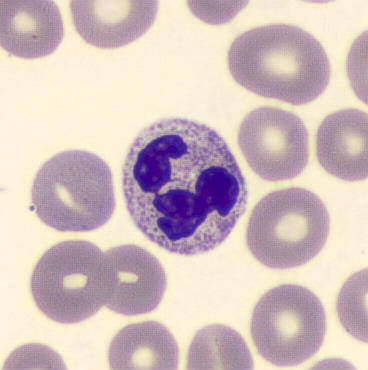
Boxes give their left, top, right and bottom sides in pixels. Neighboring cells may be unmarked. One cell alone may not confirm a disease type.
Blood smear, cell morphology.
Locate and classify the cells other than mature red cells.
Neutrophil: left=121, top=116, right=249, bottom=258